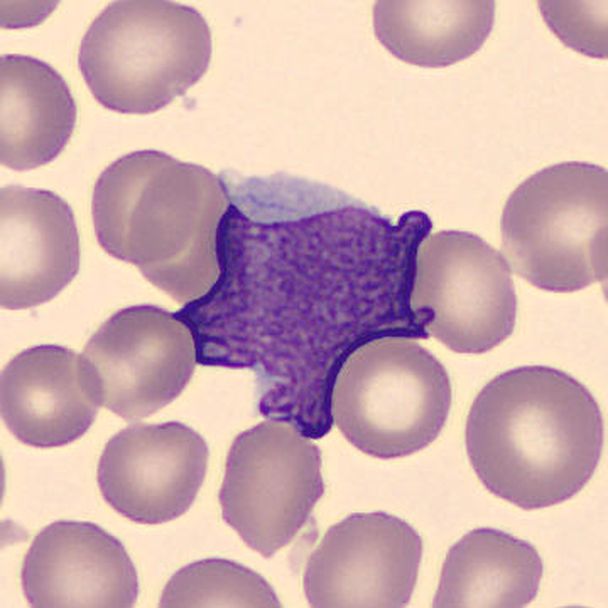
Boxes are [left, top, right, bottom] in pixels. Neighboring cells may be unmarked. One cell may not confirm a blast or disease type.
Microscope photo of a blood film.
[179, 169, 434, 441]: myeloblast